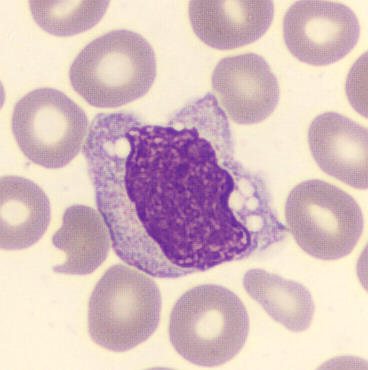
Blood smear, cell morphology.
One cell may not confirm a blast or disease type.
The cell is a monocyte.